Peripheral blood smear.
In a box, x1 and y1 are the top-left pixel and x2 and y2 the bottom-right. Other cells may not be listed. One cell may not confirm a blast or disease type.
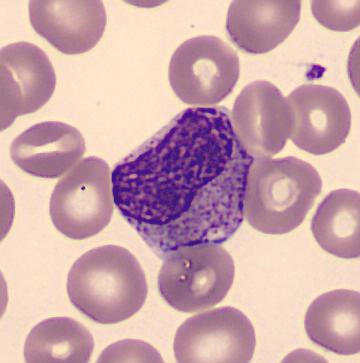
Metamyelocyte: x1=110 y1=105 x2=253 y2=260